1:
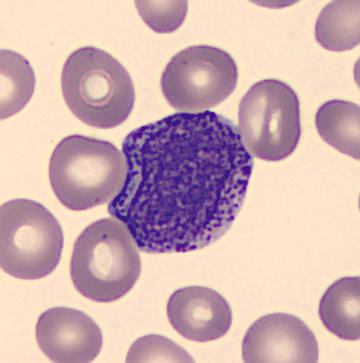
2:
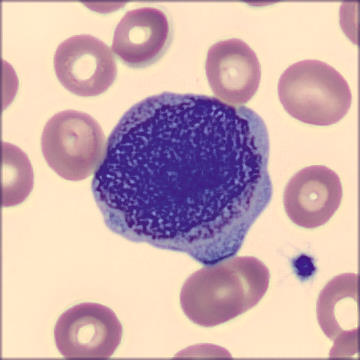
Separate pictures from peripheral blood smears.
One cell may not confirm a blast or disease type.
1: myelocyte
2: acute promyelocytic leukemia (AML-M3) cell